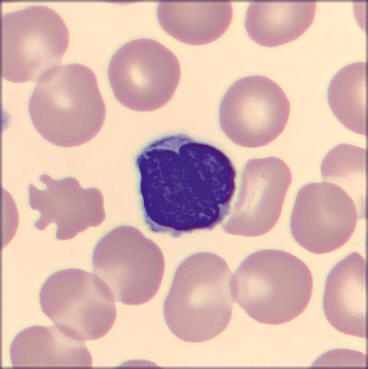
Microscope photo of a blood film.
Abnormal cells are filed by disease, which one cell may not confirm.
The cell is a Sézary cell.